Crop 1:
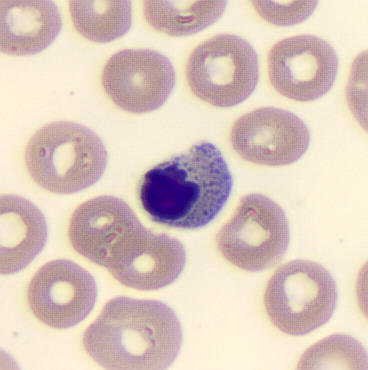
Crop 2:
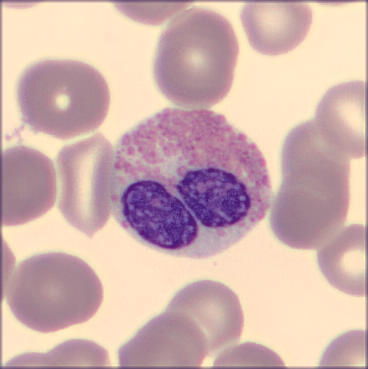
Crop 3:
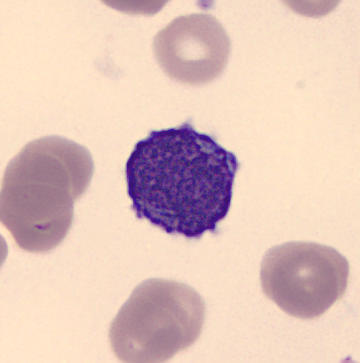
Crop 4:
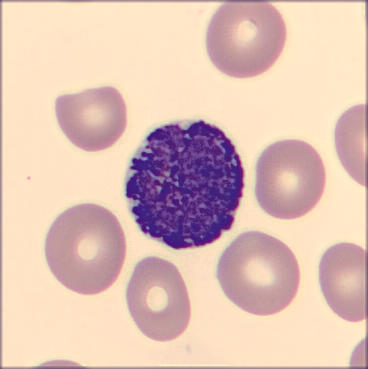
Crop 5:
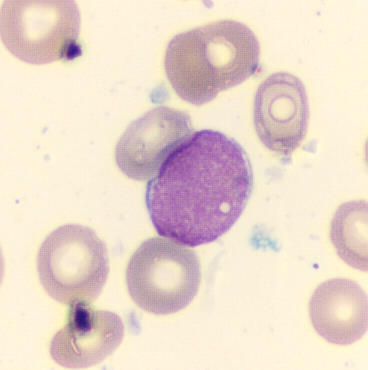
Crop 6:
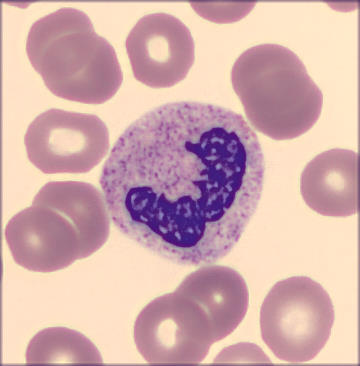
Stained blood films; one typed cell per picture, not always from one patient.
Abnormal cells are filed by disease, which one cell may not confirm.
Crop 1: erythroblast
Crop 2: eosinophil
Crop 3: acute promyelocytic leukemia (AML-M3) cell
Crop 4: basophil
Crop 5: lymphoblast
Crop 6: neutrophil